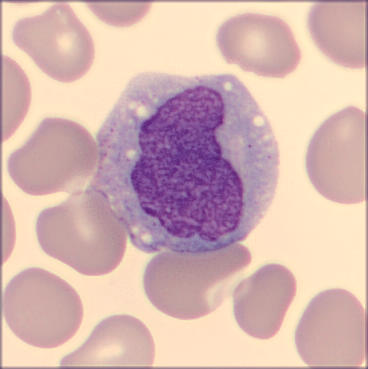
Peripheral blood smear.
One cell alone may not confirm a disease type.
Classified as a monocyte.